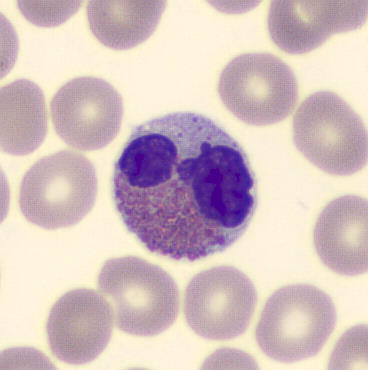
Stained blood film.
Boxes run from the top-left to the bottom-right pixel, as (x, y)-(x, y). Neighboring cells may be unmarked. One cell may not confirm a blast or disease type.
(110, 109)-(260, 263): eosinophil